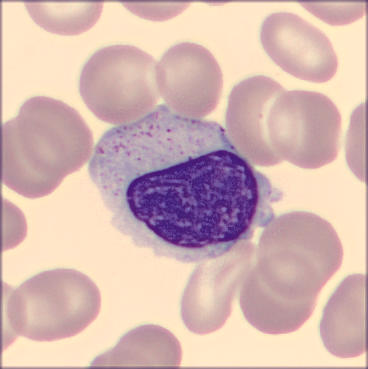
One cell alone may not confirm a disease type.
Blood smear, cell morphology.
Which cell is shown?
Large granular lymphocyte.